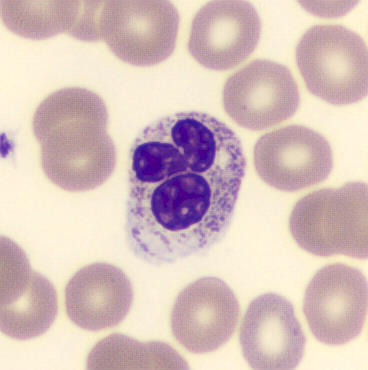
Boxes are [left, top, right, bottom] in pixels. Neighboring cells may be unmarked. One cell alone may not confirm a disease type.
Microscope photo of a blood film.
[123, 107, 247, 266]: neutrophil